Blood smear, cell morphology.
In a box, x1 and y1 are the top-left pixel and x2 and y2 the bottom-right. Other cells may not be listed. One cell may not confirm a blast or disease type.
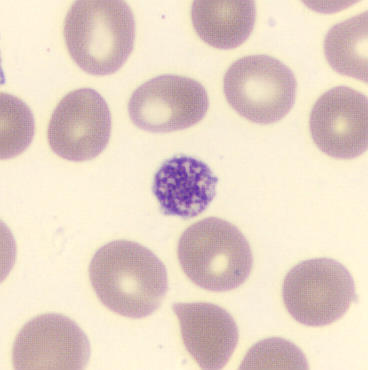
x1=148 y1=140 x2=235 y2=224: giant platelet